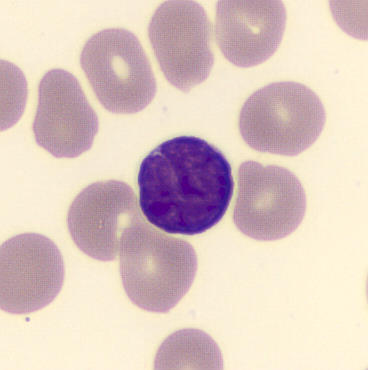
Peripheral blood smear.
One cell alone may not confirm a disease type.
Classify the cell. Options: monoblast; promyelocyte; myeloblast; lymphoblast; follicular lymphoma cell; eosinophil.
Follicular lymphoma cell.